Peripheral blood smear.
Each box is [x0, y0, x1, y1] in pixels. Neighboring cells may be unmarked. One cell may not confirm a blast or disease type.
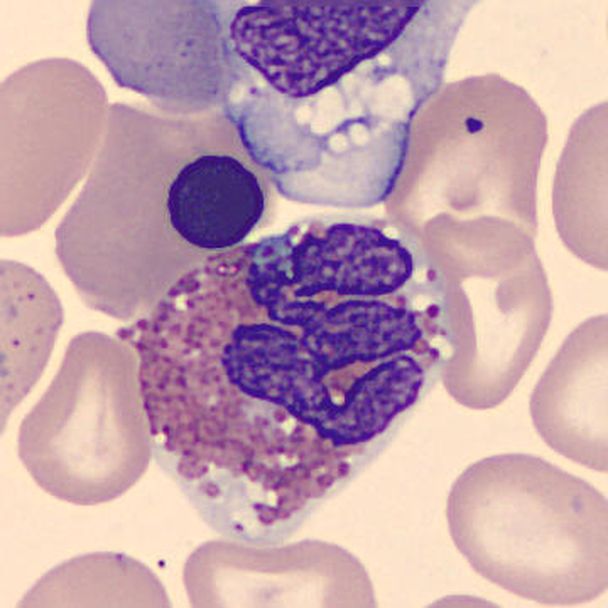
[139, 210, 440, 544]: eosinophil